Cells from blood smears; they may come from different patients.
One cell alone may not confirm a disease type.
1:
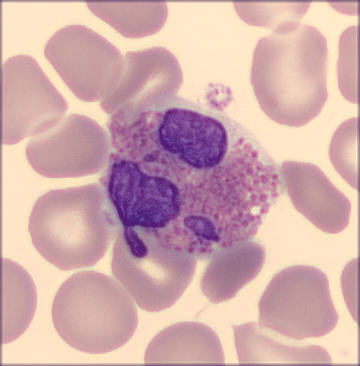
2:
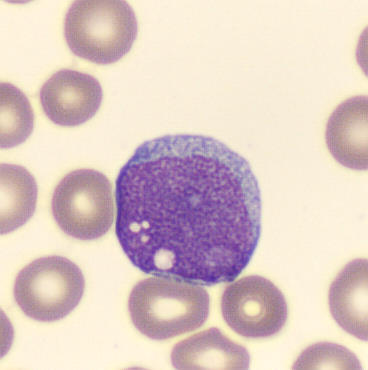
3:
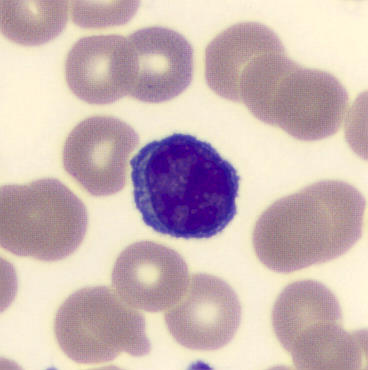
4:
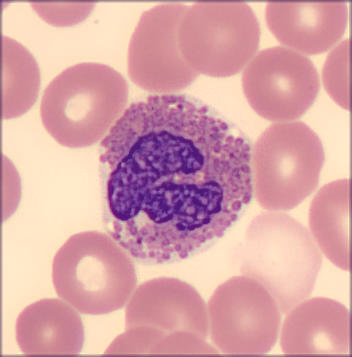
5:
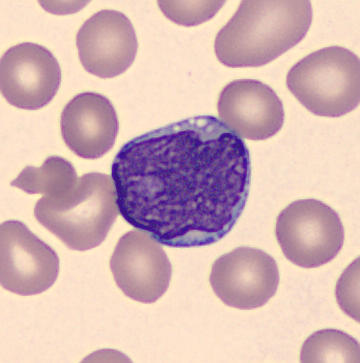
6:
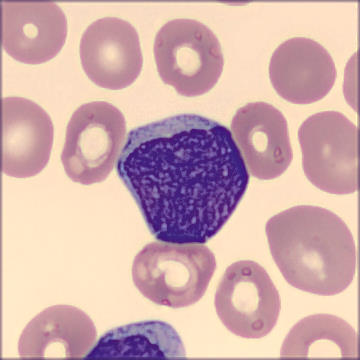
1: eosinophil
2: undifferentiated blast
3: lymphocyte
4: eosinophil
5: lymphoblast
6: undifferentiated blast